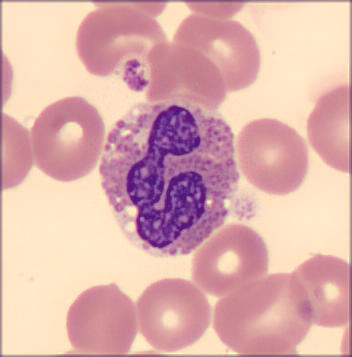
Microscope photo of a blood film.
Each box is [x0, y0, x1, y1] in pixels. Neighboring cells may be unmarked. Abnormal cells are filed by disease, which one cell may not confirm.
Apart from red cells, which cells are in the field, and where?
Eosinophil: [98, 101, 239, 259]